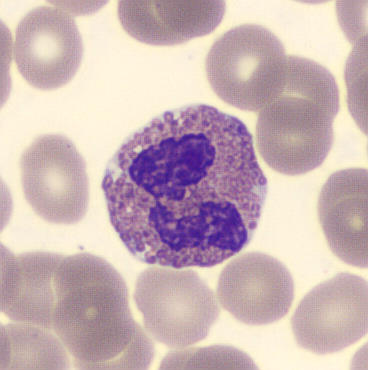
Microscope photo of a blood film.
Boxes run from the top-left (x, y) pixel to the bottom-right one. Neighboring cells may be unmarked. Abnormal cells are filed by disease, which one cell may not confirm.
Eosinophil: (99, 102) to (270, 270)